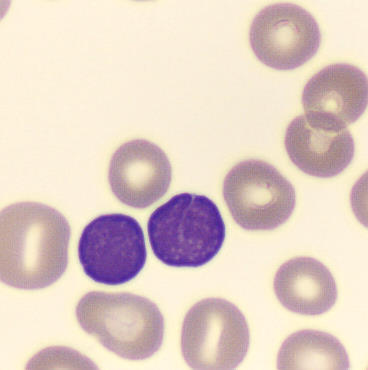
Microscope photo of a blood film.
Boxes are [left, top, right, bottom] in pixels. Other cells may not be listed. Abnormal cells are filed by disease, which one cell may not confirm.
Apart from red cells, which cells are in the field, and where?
Follicular lymphoma cell: [75, 211, 150, 286]
Follicular lymphoma cell: [145, 190, 227, 270]